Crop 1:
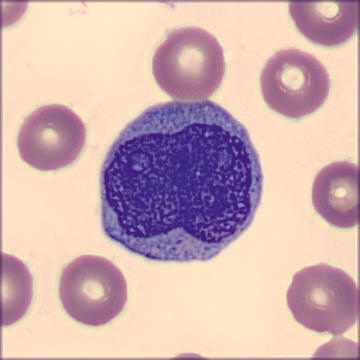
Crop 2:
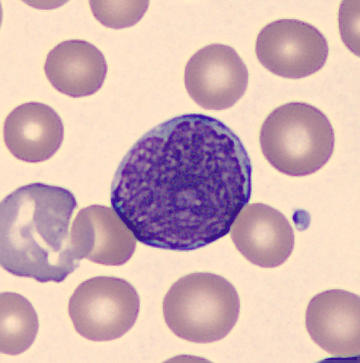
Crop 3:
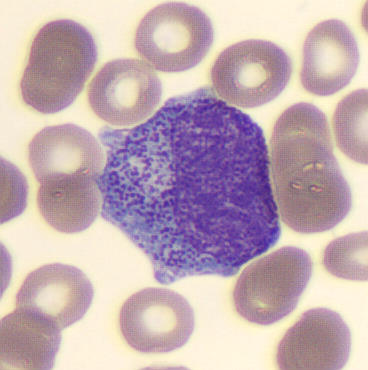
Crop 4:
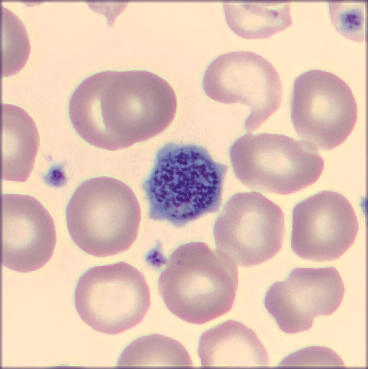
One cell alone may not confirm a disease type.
Cells from blood smears; they may come from different patients.
Crop 1: acute promyelocytic leukemia (AML-M3) cell
Crop 2: lymphoblast
Crop 3: promyelocyte
Crop 4: giant platelet